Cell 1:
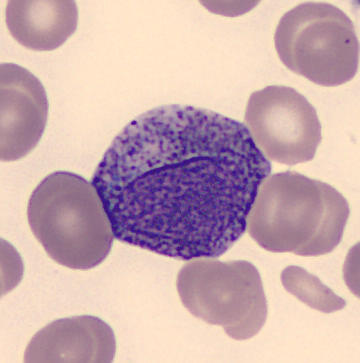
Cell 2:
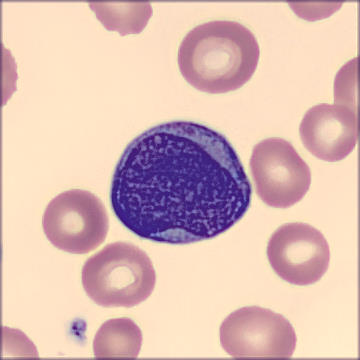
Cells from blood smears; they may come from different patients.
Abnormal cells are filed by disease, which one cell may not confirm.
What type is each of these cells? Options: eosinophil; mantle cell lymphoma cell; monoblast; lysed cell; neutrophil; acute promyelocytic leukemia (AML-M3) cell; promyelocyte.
Cell 1: promyelocyte
Cell 2: acute promyelocytic leukemia (AML-M3) cell